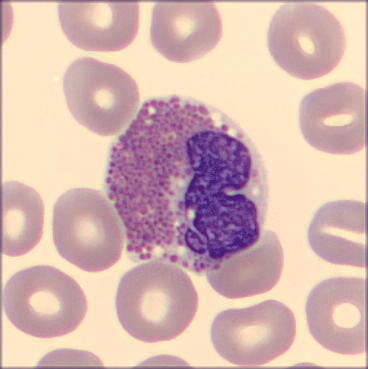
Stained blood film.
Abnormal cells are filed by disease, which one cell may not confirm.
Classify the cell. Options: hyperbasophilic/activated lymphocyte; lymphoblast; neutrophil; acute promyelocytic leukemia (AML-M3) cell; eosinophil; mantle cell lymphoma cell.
The cell is an eosinophil.